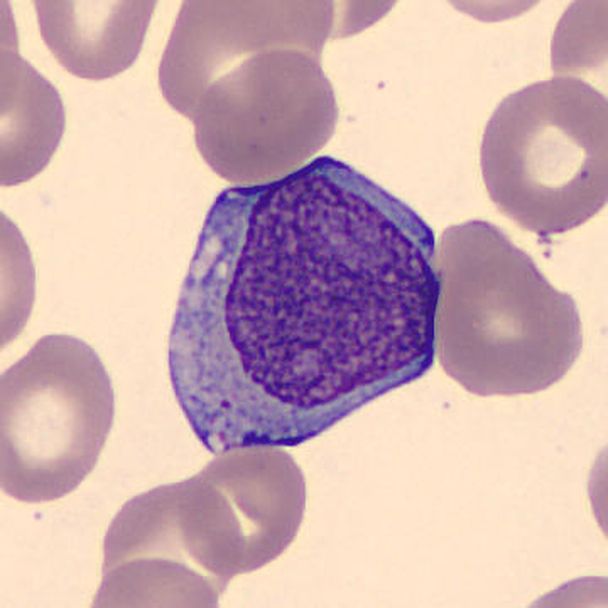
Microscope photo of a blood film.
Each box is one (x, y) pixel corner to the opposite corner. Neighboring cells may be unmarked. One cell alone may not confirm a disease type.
Myeloblast: (162, 152) to (438, 455)